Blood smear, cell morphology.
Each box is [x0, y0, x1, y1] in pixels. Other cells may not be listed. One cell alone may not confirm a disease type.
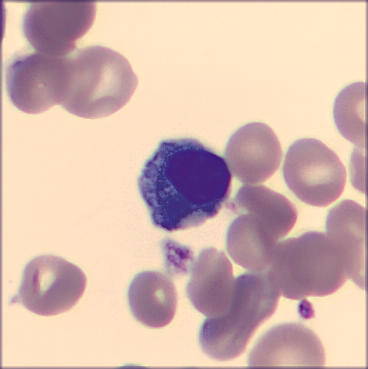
Erythroblast: [136, 134, 230, 230]